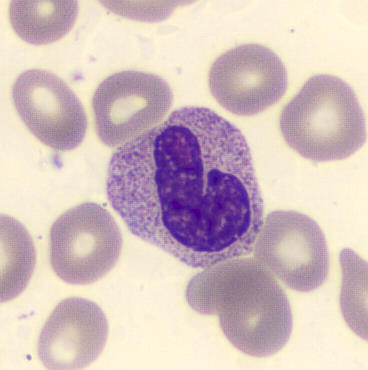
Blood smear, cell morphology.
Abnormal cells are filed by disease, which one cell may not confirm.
Metamyelocyte.